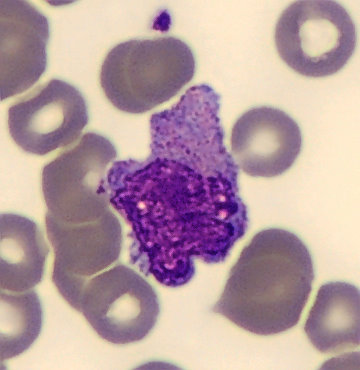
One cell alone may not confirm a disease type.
Peripheral blood smear.
Monocyte.